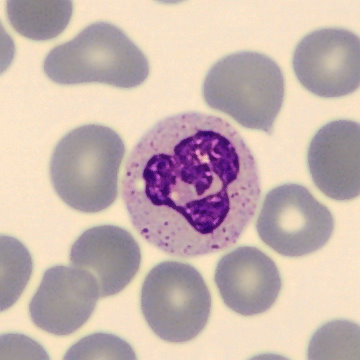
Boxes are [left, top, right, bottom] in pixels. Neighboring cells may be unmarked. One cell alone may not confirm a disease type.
Blood smear, cell morphology.
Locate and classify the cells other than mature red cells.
Neutrophil: [120, 110, 262, 259]